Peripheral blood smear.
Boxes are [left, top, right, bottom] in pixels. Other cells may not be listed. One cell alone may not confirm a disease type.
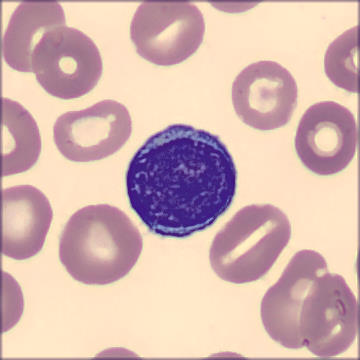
[125, 119, 238, 235]: lymphocyte